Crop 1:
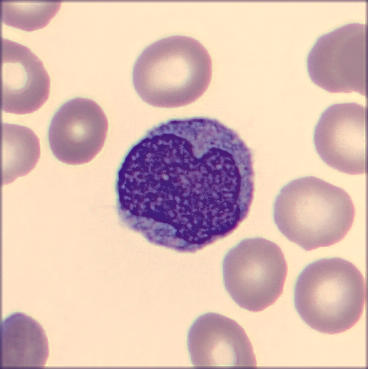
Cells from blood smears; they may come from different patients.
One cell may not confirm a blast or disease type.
Monocyte.
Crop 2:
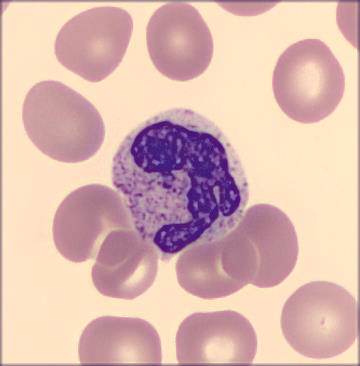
Neutrophil.